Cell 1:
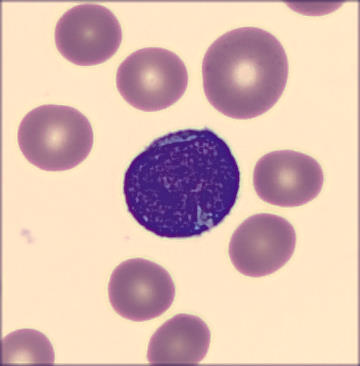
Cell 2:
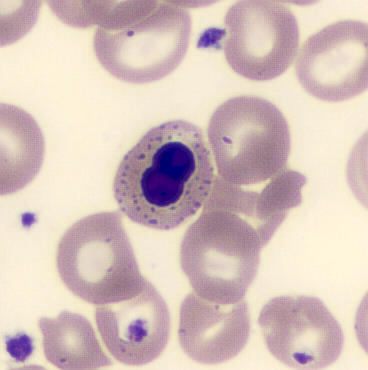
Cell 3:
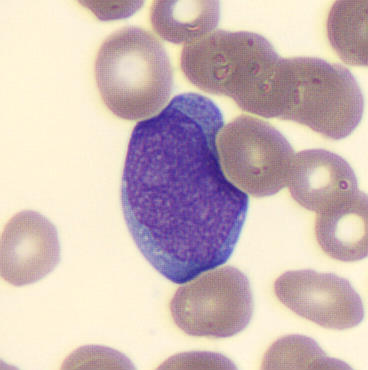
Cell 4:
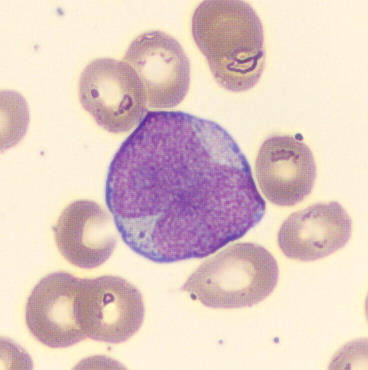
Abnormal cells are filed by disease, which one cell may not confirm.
Cells from blood smears; they may come from different patients.
Cell 1: follicular lymphoma cell
Cell 2: erythroblast
Cell 3: undifferentiated blast
Cell 4: acute promyelocytic leukemia (AML-M3) cell